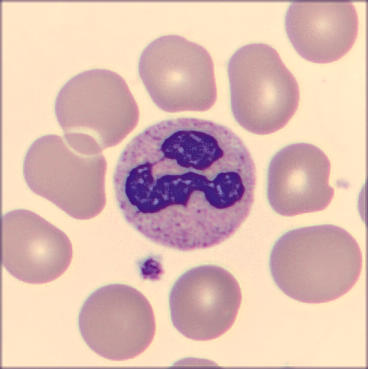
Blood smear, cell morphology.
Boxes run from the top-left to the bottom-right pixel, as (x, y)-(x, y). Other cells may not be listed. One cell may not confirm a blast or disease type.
(113, 114)-(257, 252): neutrophil